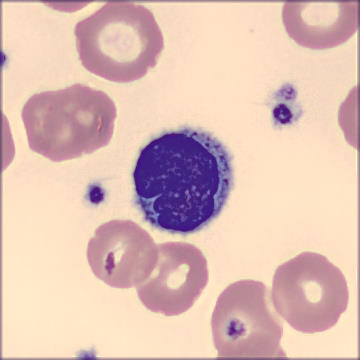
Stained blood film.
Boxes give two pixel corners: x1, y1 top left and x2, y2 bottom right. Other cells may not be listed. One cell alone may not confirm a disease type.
Large granular lymphocyte: x1=131 y1=122 x2=236 y2=234